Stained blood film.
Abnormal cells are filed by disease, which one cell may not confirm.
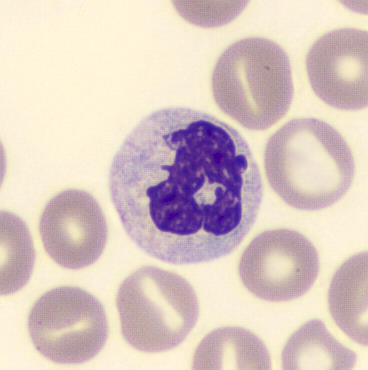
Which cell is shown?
Neutrophil.